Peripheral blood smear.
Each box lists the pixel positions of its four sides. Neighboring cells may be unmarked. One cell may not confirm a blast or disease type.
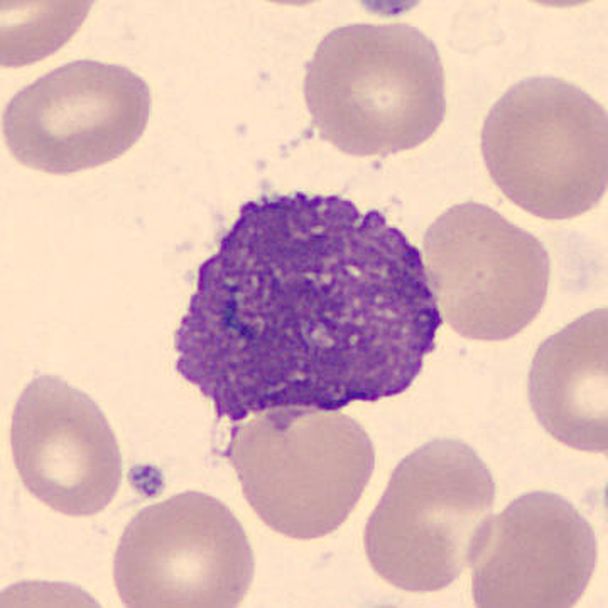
Lysed cell: left=171, top=189, right=444, bottom=423